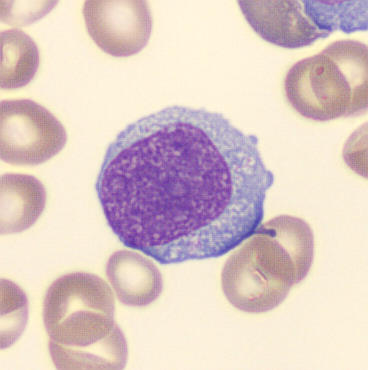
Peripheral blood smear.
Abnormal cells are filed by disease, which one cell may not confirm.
Hyperbasophilic/activated lymphocyte.